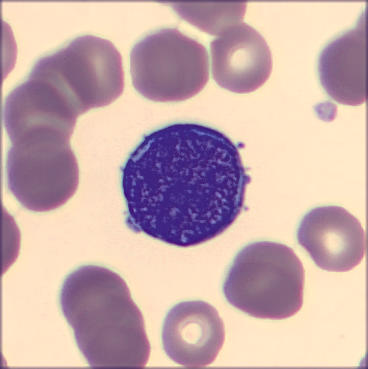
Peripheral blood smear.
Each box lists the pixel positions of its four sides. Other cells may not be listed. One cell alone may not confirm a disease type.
Lymphoblast: left=117, top=118, right=250, bottom=248